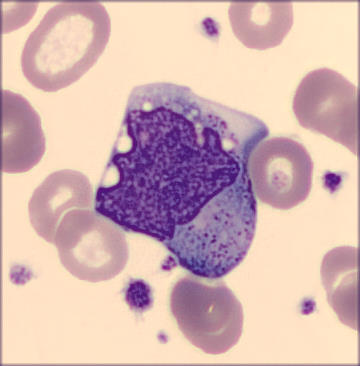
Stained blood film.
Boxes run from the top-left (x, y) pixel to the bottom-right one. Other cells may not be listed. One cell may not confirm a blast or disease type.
Monocyte: (92, 81) to (265, 279)